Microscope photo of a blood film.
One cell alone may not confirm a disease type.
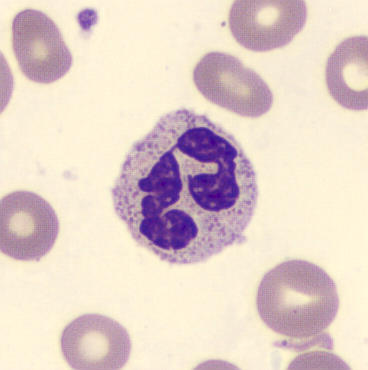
This is a neutrophil.